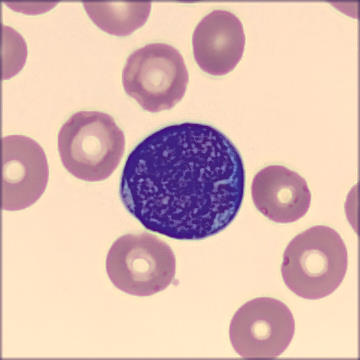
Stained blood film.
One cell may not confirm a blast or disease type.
The cell is a lymphoblast.